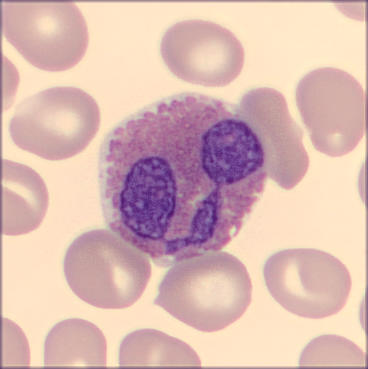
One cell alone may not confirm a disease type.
Stained blood film.
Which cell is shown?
Eosinophil.